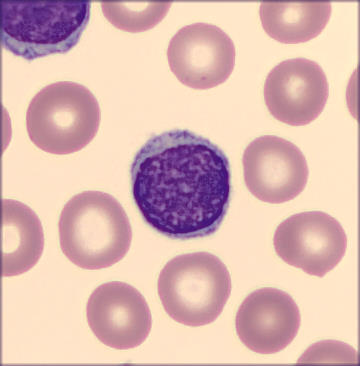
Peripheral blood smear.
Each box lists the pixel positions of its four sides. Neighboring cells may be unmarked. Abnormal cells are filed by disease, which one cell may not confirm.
left=129, top=126, right=232, bottom=240: chronic lymphocytic leukemia cell